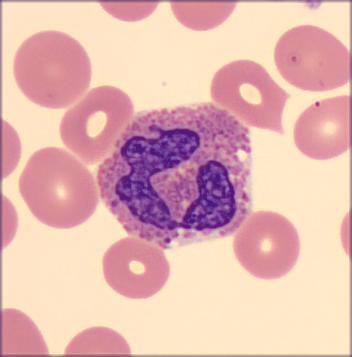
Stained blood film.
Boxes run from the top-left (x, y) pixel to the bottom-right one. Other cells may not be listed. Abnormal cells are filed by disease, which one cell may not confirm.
(97, 100) to (253, 250): eosinophil